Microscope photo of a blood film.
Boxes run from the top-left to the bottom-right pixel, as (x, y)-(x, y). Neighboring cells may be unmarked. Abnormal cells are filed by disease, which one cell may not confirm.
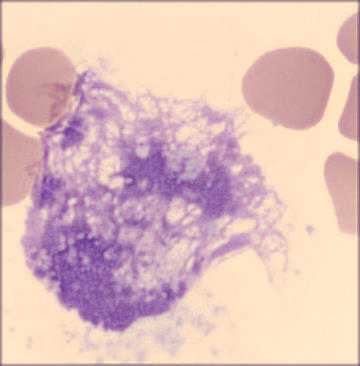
Lysed cell: (20, 61)-(280, 347)